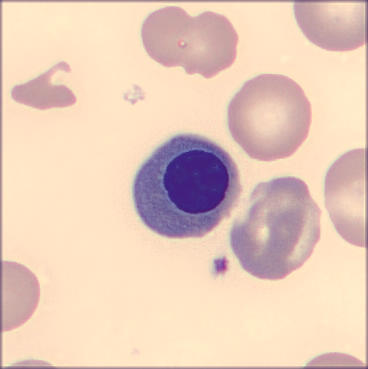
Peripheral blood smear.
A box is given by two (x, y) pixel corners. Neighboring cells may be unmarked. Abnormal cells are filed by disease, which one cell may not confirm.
(130, 131)-(241, 240): erythroblast